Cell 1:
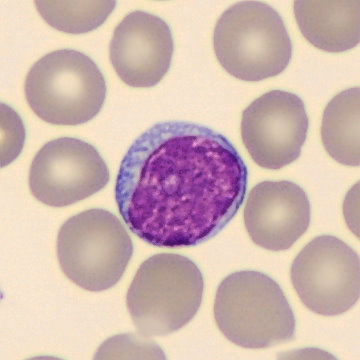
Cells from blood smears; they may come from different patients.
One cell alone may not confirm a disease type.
Chronic lymphocytic leukemia cell.
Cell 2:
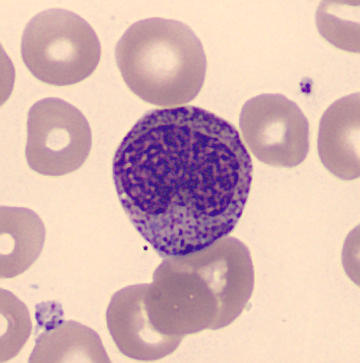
Metamyelocyte.